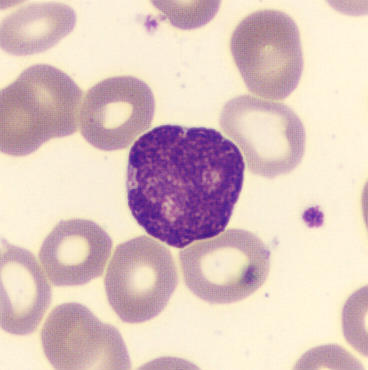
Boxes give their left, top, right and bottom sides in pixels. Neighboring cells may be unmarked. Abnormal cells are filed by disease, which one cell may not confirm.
Peripheral blood smear.
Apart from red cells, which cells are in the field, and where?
Myeloblast: left=123, top=122, right=246, bottom=249